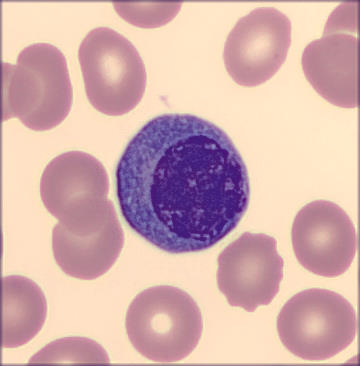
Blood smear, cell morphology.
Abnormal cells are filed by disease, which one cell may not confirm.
This is a hyperbasophilic/activated lymphocyte.